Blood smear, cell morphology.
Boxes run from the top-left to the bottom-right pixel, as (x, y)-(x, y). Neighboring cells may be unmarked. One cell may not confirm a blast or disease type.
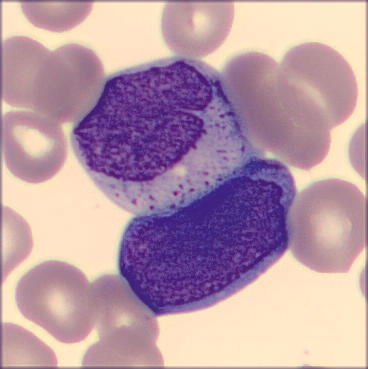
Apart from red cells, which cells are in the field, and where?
Myeloblast: (83, 48)-(269, 200)
Myeloblast: (121, 152)-(315, 369)